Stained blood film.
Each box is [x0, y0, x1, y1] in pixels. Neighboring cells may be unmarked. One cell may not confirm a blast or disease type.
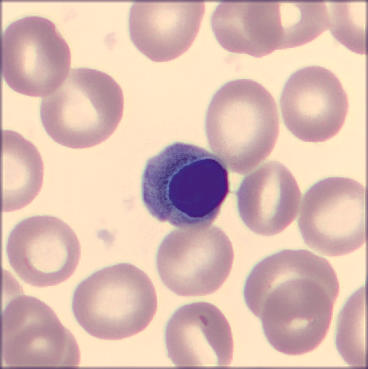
[137, 140, 228, 227]: erythroblast